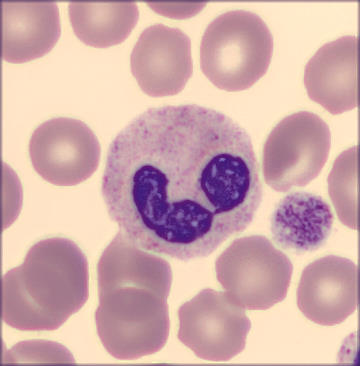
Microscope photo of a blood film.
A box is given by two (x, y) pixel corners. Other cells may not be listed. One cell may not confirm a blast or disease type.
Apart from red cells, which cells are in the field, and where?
Neutrophil: (101, 102)-(262, 260)